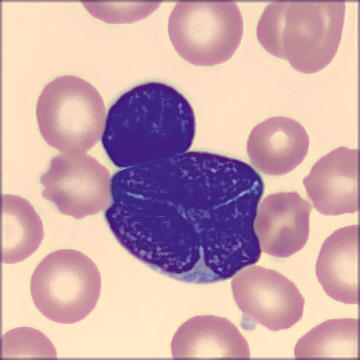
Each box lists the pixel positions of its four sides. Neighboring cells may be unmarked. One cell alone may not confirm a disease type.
Blood smear, cell morphology.
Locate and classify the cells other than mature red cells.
Undifferentiated blast: left=101, top=77, right=197, bottom=168
Undifferentiated blast: left=103, top=148, right=267, bottom=287